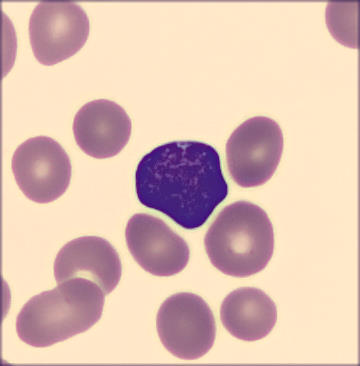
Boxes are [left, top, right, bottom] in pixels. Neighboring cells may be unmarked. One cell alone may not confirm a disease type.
Peripheral blood smear.
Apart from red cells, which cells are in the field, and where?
Follicular lymphoma cell: [133, 139, 228, 228]